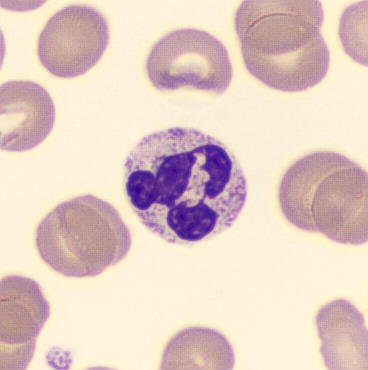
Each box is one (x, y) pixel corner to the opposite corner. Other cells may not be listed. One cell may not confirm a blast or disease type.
Microscope photo of a blood film.
Neutrophil: (122, 123) to (249, 246)